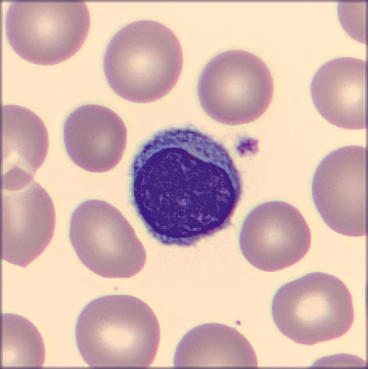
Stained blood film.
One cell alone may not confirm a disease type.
This is a lymphocyte.